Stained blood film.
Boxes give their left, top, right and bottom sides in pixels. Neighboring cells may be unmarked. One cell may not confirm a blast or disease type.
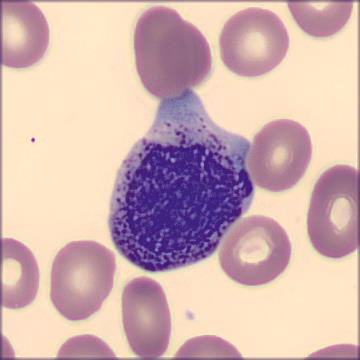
Acute promyelocytic leukemia (AML-M3) cell: left=106, top=90, right=256, bottom=273